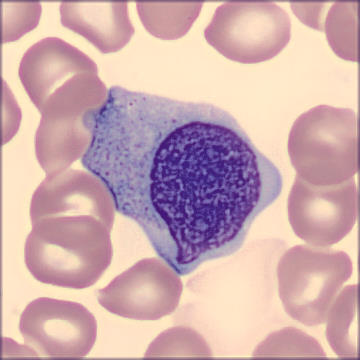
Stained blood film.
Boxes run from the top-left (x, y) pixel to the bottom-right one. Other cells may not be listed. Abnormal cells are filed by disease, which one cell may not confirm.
Large granular lymphocyte: (79, 86) to (277, 277)